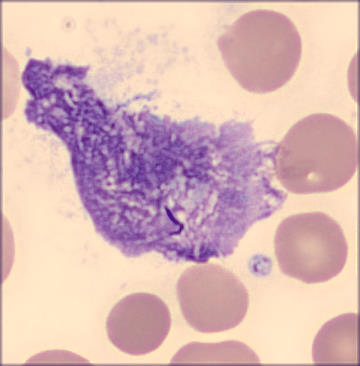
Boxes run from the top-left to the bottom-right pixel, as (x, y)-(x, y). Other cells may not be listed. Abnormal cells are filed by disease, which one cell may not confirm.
Blood smear, cell morphology.
Lysed cell: (67, 106)-(285, 264)